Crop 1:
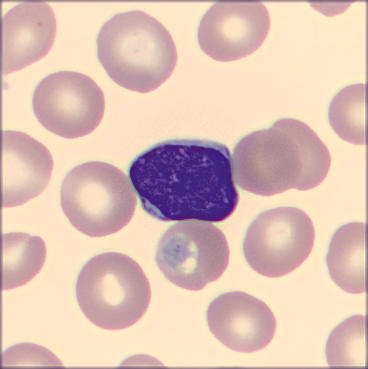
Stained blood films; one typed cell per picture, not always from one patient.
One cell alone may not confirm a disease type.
Chronic lymphocytic leukemia cell.
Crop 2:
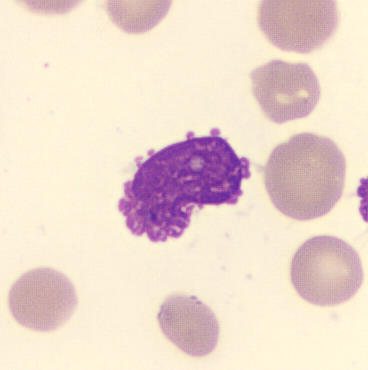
Lysed cell.
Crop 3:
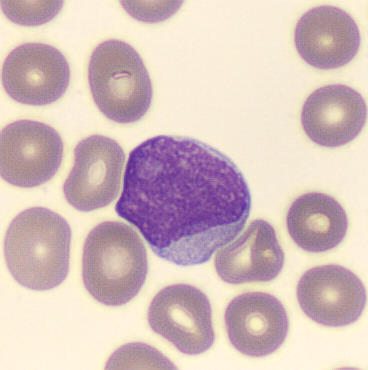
Undifferentiated blast.
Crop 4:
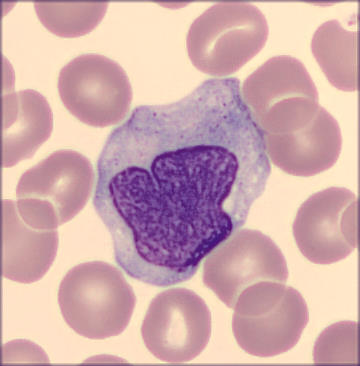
Monocyte.
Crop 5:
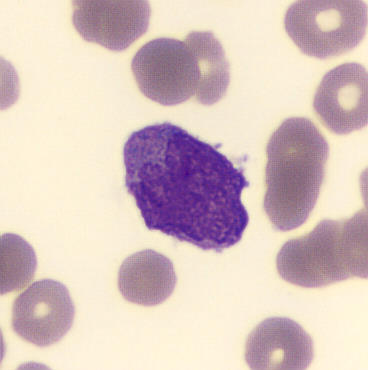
Acute promyelocytic leukemia (AML-M3) cell.
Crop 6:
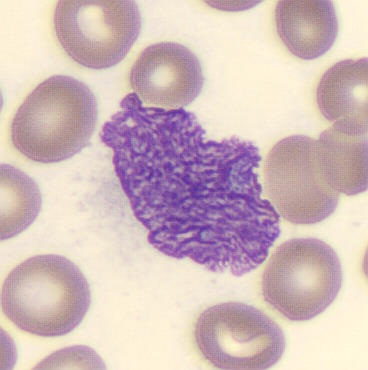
Lysed cell.
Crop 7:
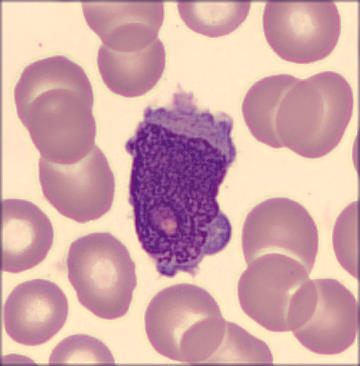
Mantle cell lymphoma cell.
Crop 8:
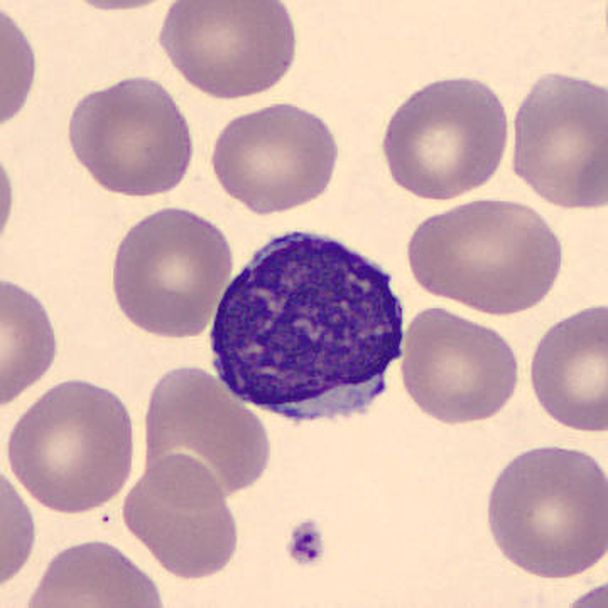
Lymphocyte.